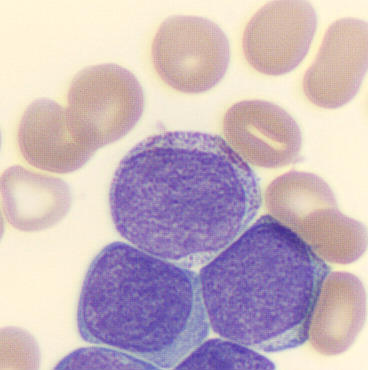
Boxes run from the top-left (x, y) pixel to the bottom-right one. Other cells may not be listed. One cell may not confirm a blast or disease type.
Stained blood film.
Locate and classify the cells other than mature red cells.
3 cells are marked: myeloblast (3).
Myeloblast: (71, 263) to (190, 350)
Myeloblast: (104, 125) to (261, 262)
Myeloblast: (200, 214) to (328, 354)